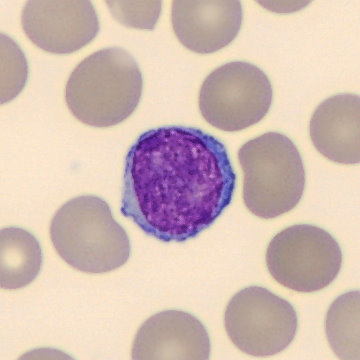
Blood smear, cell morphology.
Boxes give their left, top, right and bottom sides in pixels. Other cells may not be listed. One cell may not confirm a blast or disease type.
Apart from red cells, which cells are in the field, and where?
Lymphocyte: left=119, top=121, right=238, bottom=245